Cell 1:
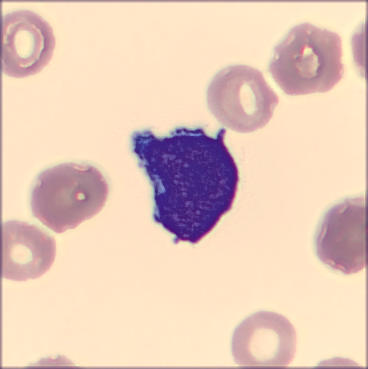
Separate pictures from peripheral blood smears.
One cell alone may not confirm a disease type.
Lymphoblast.
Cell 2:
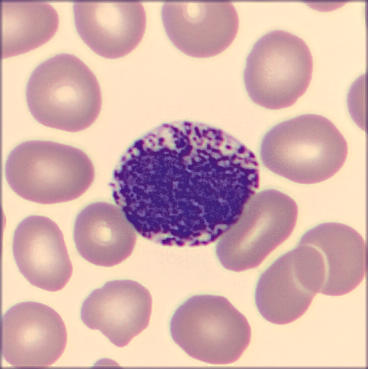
Basophil.
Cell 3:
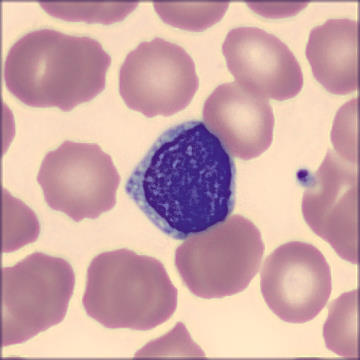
Chronic lymphocytic leukemia cell.
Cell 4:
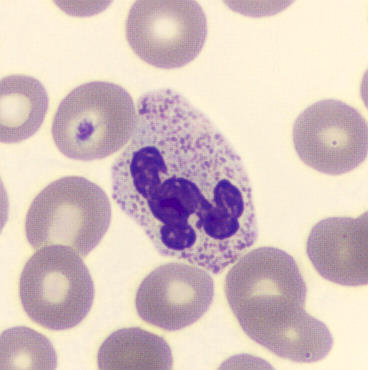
Neutrophil.